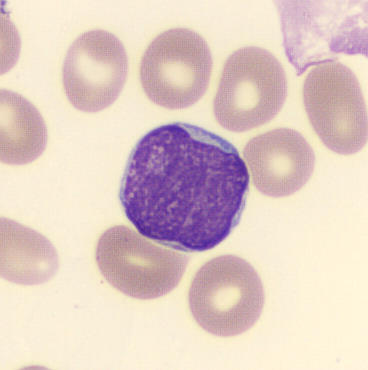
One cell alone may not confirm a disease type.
Blood smear, cell morphology.
Classified as a mantle cell lymphoma cell.